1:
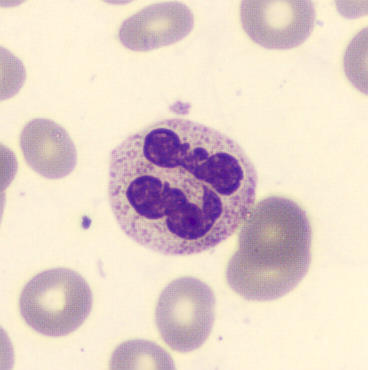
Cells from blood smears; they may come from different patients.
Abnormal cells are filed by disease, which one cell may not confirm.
Neutrophil.
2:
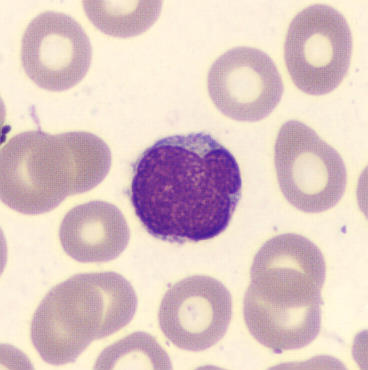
Mantle cell lymphoma cell.
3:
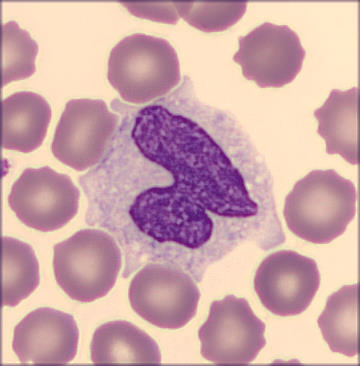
Monocyte.
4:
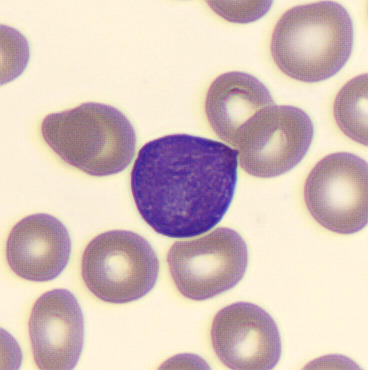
Lymphoblast.